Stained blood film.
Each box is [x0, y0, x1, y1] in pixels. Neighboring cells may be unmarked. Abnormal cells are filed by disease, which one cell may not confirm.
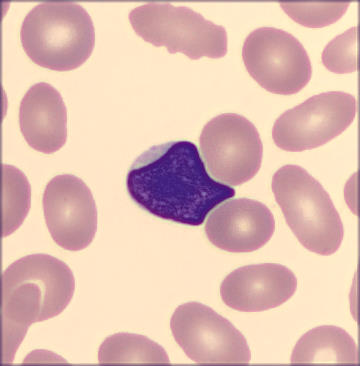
Lymphoblast: [124, 138, 228, 227]